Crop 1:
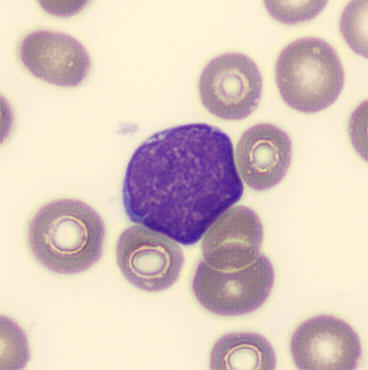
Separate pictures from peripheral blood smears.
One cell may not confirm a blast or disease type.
Lymphoblast.
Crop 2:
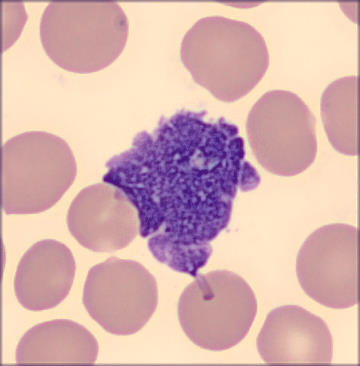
Lysed cell.
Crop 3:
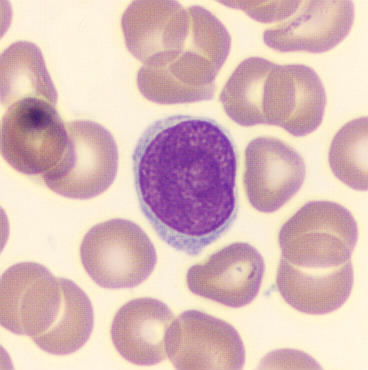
Sézary cell.
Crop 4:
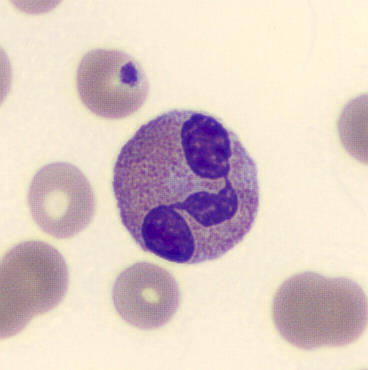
Eosinophil.